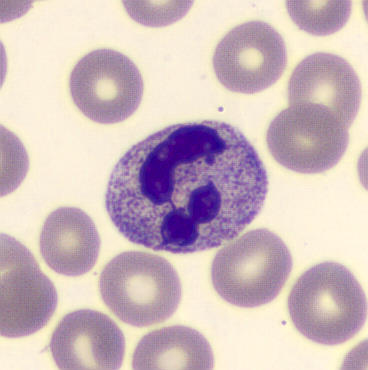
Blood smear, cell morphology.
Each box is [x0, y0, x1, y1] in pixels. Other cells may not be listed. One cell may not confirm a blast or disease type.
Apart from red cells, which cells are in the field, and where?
Neutrophil: [101, 117, 270, 257]